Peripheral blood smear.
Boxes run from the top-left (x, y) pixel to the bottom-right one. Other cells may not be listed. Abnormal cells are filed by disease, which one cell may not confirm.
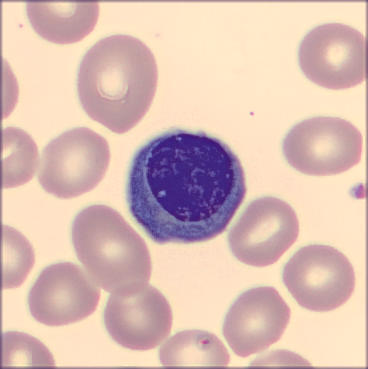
Erythroblast: (124, 126) to (246, 245)